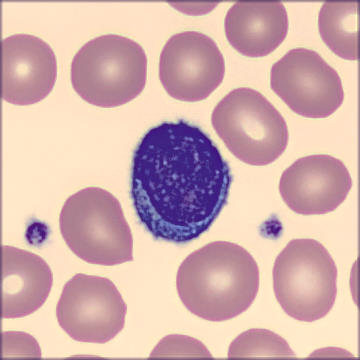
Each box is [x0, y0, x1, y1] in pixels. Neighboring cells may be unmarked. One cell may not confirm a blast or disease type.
Microscope photo of a blood film.
[127, 117, 234, 244]: chronic lymphocytic leukemia cell